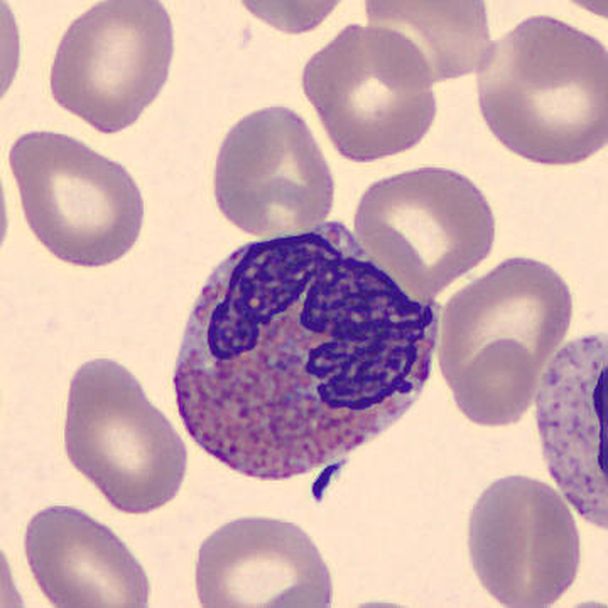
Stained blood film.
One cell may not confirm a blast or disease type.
This is an eosinophil.